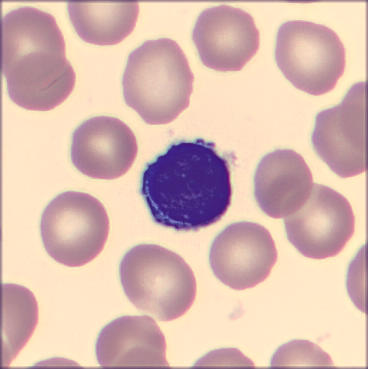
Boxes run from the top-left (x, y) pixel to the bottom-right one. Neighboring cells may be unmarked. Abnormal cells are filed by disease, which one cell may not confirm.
Microscope photo of a blood film.
Lymphocyte: (138, 135) to (232, 232)